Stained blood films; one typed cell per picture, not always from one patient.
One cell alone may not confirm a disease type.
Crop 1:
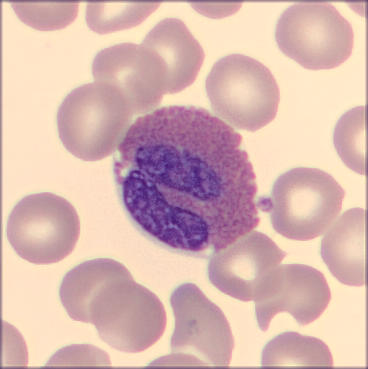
Eosinophil.
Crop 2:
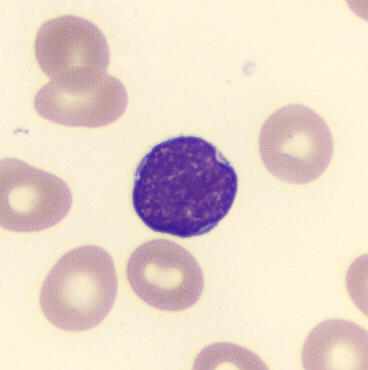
Mantle cell lymphoma cell.
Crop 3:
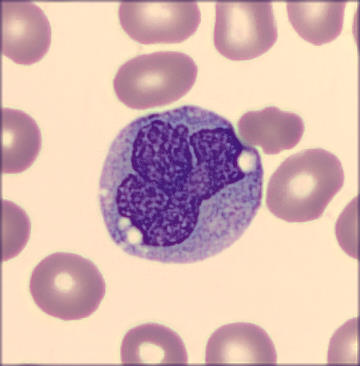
Monocyte.